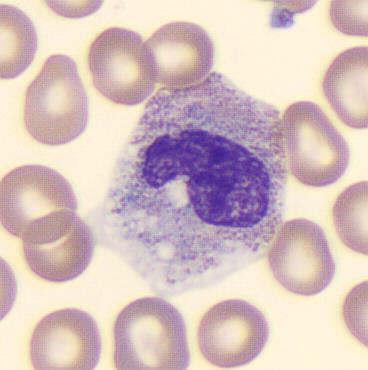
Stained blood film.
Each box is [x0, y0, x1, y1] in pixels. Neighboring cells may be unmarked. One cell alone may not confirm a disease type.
[102, 68, 290, 296]: metamyelocyte